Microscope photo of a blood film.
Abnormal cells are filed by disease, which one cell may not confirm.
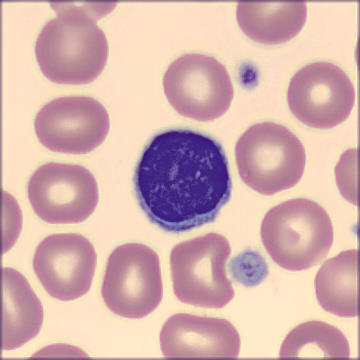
Cell type: chronic lymphocytic leukemia cell.